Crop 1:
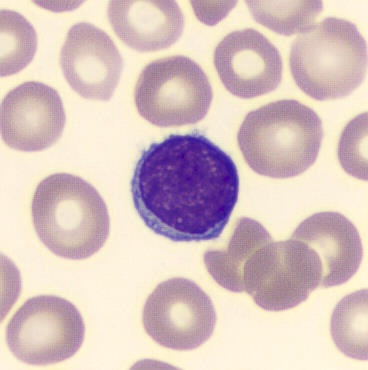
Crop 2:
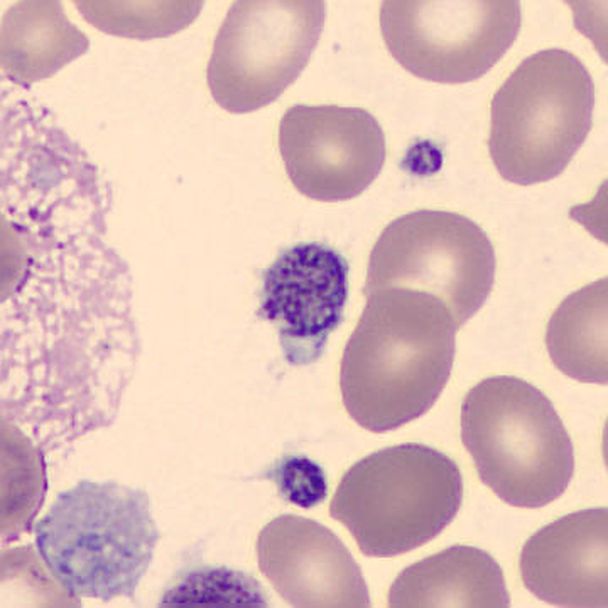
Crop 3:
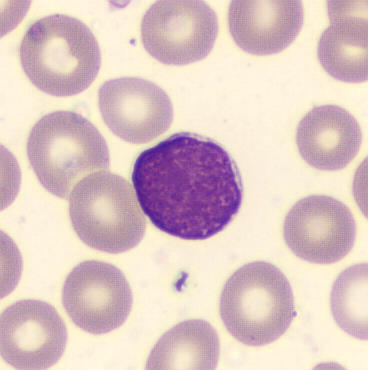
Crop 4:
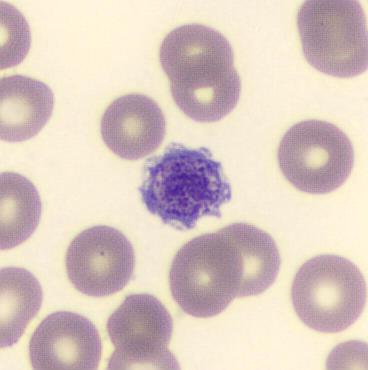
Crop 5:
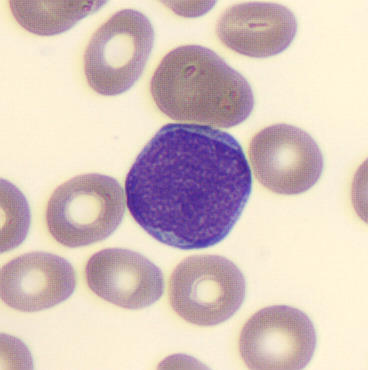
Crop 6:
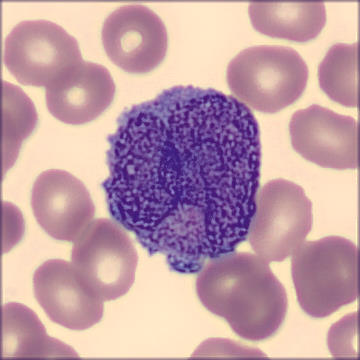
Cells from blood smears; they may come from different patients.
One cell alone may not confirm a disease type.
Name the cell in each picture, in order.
Crop 1: marginal zone lymphoma cell
Crop 2: giant platelet
Crop 3: mantle cell lymphoma cell
Crop 4: giant platelet
Crop 5: undifferentiated blast
Crop 6: acute promyelocytic leukemia (AML-M3) cell